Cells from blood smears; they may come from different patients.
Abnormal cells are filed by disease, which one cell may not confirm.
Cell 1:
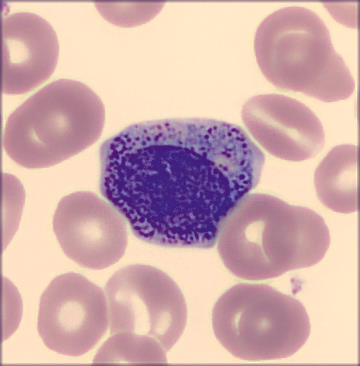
Myelocyte.
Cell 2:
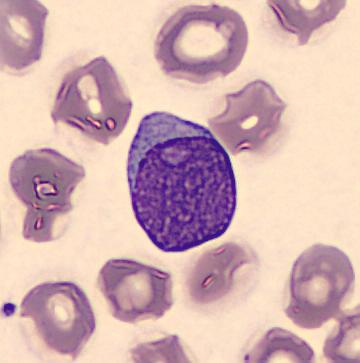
Myeloblast.
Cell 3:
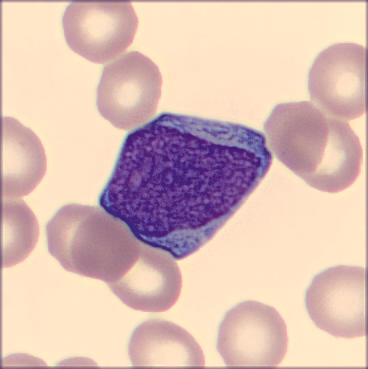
Myeloblast.